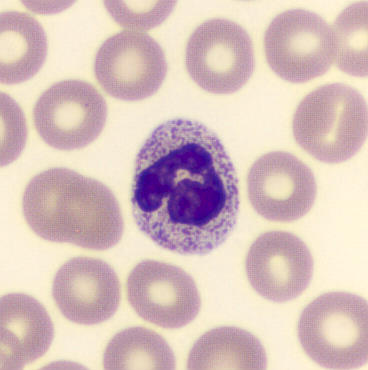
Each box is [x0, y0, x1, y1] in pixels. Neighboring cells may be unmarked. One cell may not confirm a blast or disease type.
Stained blood film.
Neutrophil: [129, 116, 242, 258]